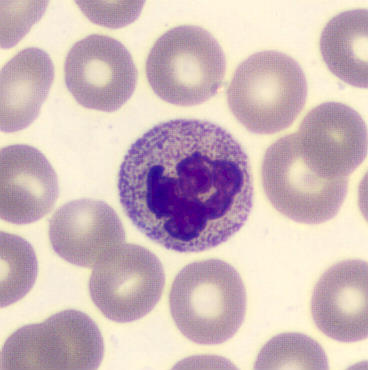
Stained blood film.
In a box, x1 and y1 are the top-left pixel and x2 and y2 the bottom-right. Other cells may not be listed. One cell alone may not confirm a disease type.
x1=115 y1=115 x2=258 y2=257: neutrophil